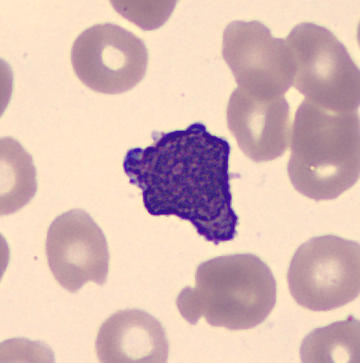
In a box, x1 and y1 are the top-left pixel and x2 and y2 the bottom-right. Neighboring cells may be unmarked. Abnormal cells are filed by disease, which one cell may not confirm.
Stained blood film.
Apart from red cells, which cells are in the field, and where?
Acute promyelocytic leukemia (AML-M3) cell: x1=122 y1=121 x2=239 y2=244